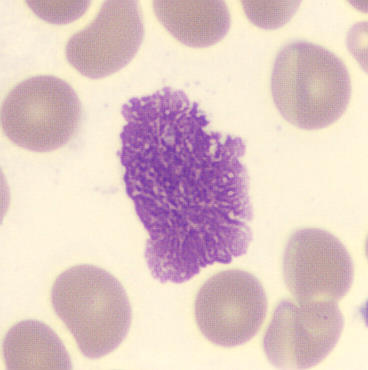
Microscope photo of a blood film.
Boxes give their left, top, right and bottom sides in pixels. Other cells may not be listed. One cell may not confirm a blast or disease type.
Lysed cell: left=115, top=86, right=255, bottom=288